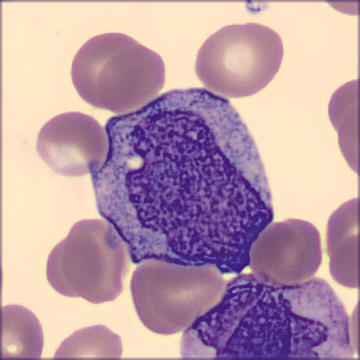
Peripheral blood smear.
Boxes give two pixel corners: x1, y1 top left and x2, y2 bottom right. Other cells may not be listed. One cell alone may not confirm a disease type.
x1=89 y1=87 x2=275 y2=272: acute promyelocytic leukemia (AML-M3) cell